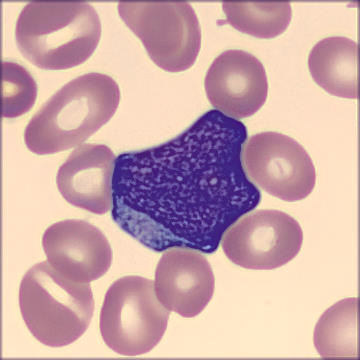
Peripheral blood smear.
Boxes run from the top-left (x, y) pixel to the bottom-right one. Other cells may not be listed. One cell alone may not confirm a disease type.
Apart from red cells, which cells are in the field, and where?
Undifferentiated blast: (110, 109) to (261, 256)